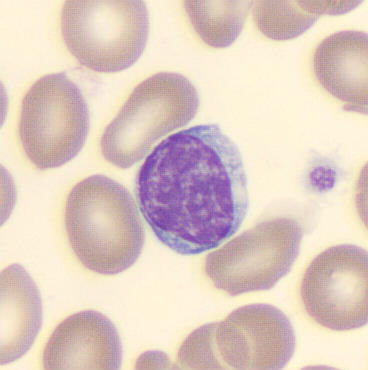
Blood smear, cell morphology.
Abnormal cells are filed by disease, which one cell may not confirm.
Chronic lymphocytic leukemia cell.